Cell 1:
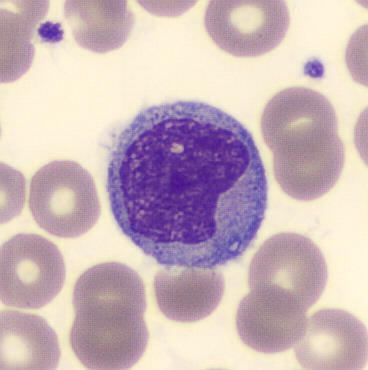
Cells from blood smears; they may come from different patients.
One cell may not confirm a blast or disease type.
Hyperbasophilic/activated lymphocyte.
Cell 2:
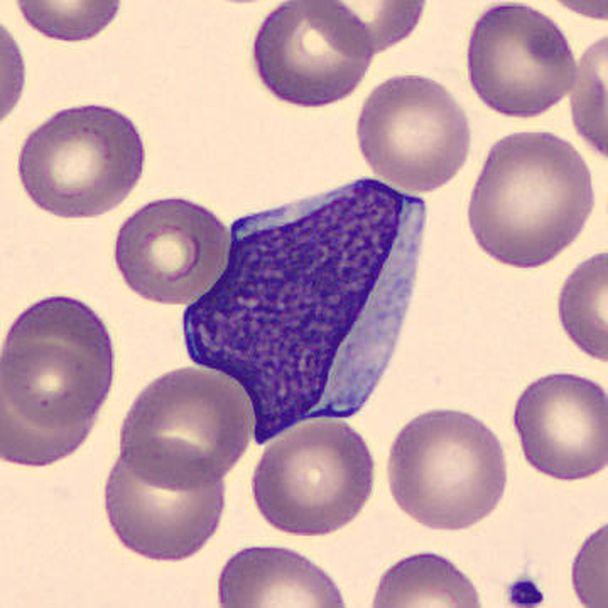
Myeloblast.